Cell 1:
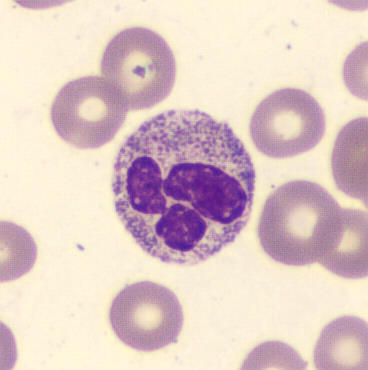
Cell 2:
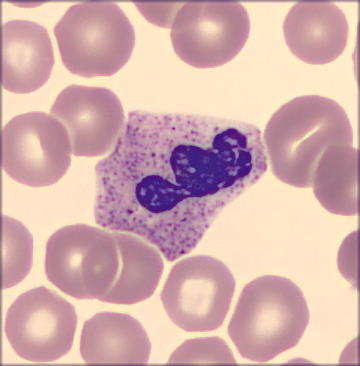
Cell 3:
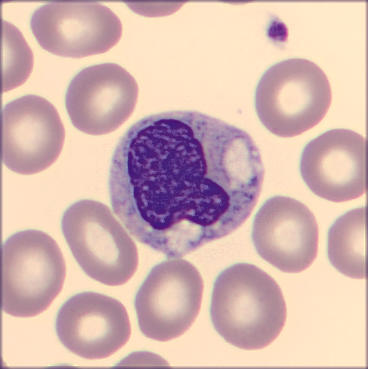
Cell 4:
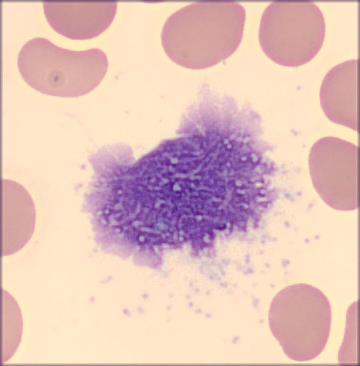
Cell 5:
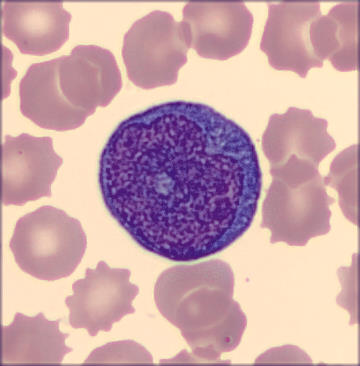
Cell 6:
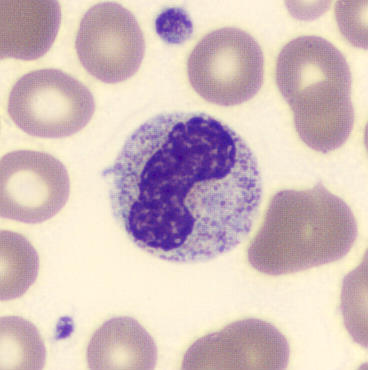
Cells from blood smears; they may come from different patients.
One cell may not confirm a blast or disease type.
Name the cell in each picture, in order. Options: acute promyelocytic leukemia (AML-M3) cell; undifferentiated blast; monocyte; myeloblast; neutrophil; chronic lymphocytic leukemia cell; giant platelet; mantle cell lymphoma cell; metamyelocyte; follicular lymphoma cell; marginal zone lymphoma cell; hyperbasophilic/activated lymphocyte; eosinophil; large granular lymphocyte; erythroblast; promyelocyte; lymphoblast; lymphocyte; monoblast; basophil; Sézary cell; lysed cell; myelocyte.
Cell 1: neutrophil
Cell 2: neutrophil
Cell 3: monocyte
Cell 4: lysed cell
Cell 5: hyperbasophilic/activated lymphocyte
Cell 6: metamyelocyte